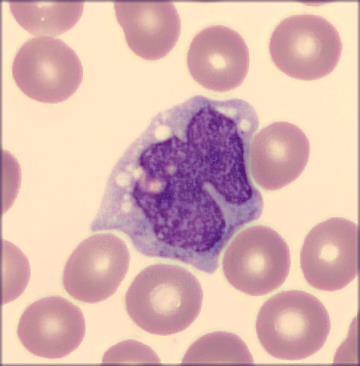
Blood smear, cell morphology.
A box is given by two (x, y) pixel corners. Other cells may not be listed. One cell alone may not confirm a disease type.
Monocyte: (93, 96)-(265, 274)